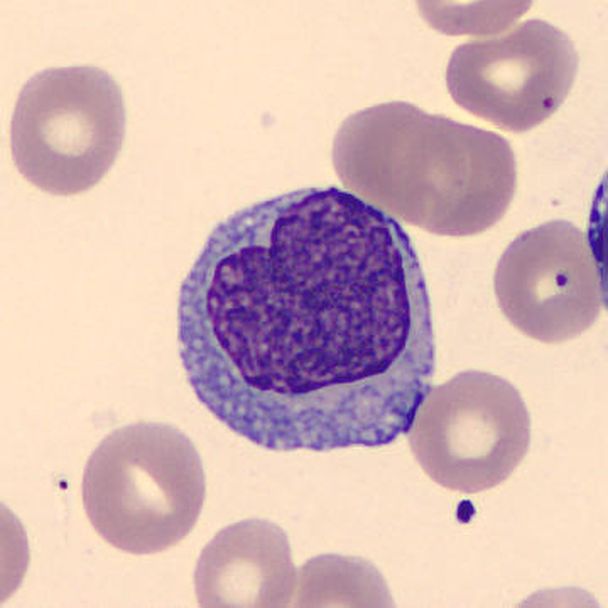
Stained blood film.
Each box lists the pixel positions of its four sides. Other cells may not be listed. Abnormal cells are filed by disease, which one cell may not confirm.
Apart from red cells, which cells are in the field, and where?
Monoblast: left=173, top=182, right=438, bottom=454
Monoblast: left=586, top=131, right=606, bottom=331